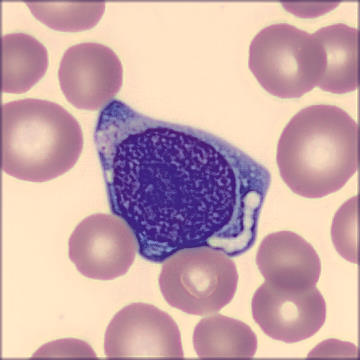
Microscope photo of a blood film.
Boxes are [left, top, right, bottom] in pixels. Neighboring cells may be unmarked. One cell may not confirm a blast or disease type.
[91, 102, 272, 264]: lymphoblast